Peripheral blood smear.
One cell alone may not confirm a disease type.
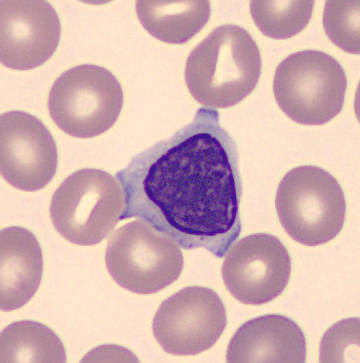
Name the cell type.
Large granular lymphocyte.